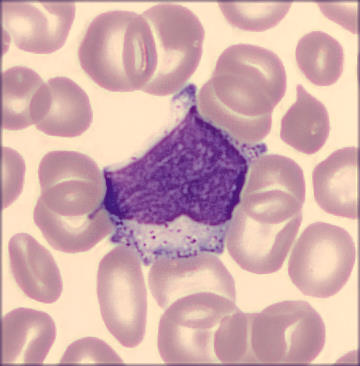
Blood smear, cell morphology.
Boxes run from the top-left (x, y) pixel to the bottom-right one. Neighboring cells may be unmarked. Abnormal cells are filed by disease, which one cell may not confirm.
Large granular lymphocyte: (99, 88) to (251, 272)